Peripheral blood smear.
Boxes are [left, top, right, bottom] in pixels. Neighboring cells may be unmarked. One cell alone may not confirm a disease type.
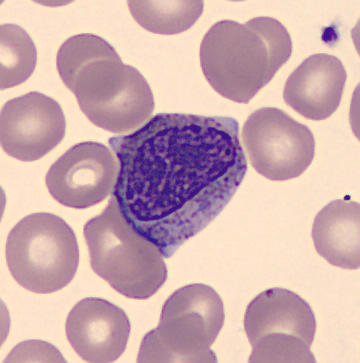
Myelocyte: [106, 111, 248, 259]